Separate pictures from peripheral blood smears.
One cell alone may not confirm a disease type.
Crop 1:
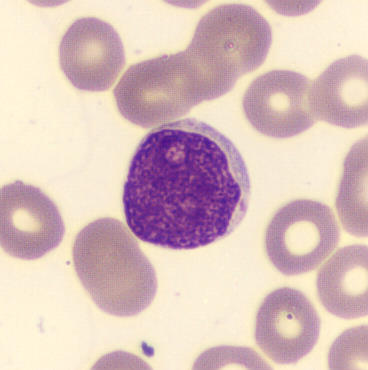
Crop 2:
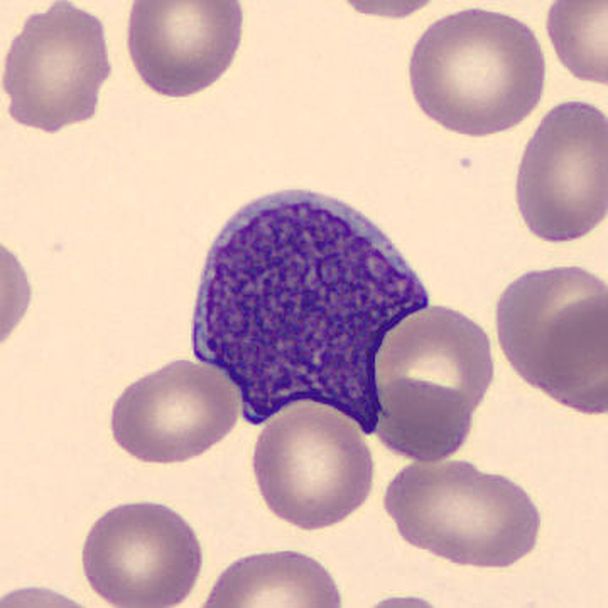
Crop 1: myeloblast
Crop 2: myeloblast